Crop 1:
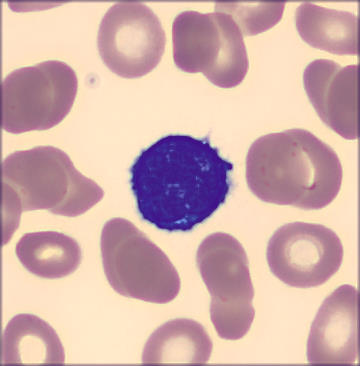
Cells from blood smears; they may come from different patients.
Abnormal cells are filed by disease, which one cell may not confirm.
Lymphocyte.
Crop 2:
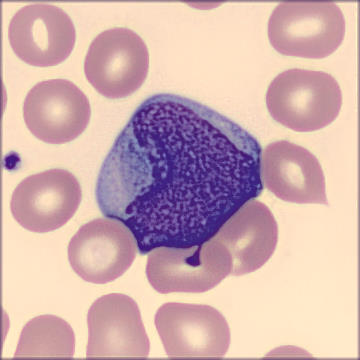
Myeloblast.
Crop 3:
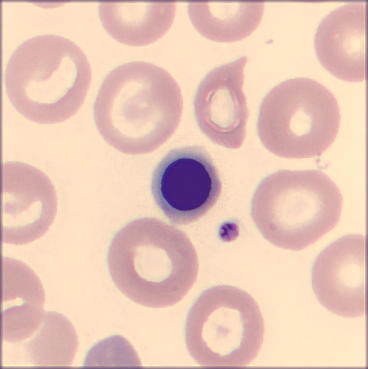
Erythroblast.
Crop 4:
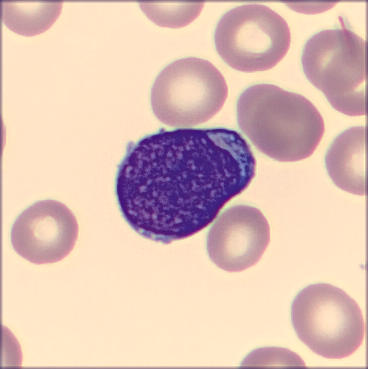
Lymphoblast.
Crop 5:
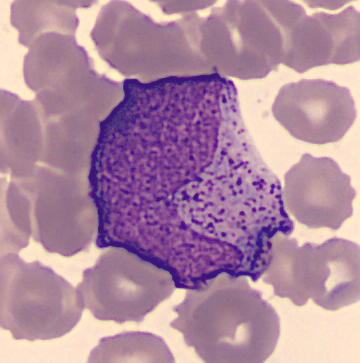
Promyelocyte.
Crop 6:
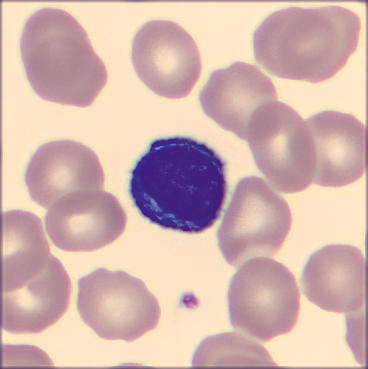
Lymphocyte.
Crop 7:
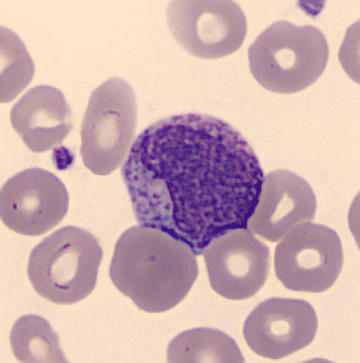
Myelocyte.
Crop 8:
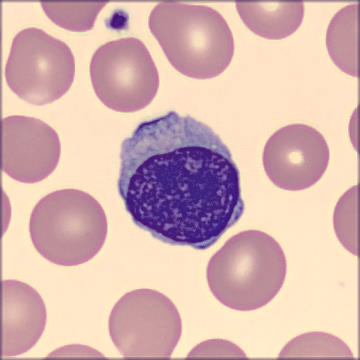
Chronic lymphocytic leukemia cell.